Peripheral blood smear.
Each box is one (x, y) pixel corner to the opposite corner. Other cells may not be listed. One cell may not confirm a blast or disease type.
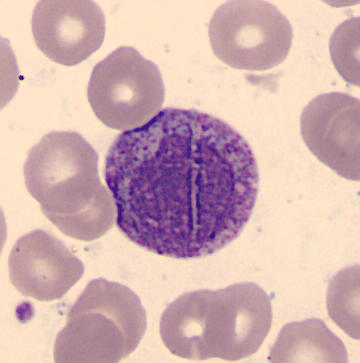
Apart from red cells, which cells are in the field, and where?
Myelocyte: (101, 105) to (261, 260)